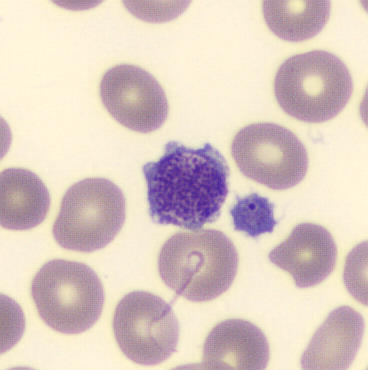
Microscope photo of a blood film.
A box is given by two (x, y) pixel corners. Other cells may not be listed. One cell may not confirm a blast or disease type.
Giant platelet: (139, 137)-(232, 231)